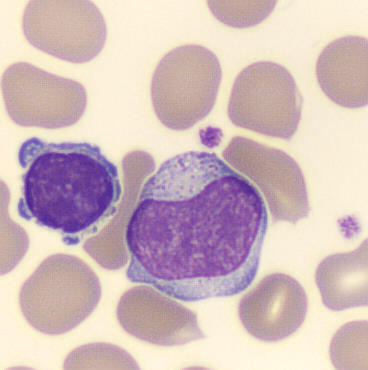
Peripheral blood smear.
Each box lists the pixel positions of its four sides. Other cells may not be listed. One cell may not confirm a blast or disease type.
Large granular lymphocyte: left=17, top=136, right=119, bottom=233
Large granular lymphocyte: left=123, top=149, right=270, bottom=303